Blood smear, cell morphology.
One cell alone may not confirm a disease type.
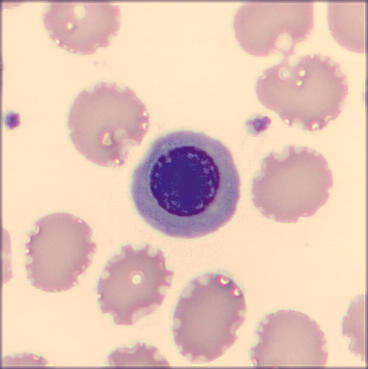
Classified as an erythroblast.